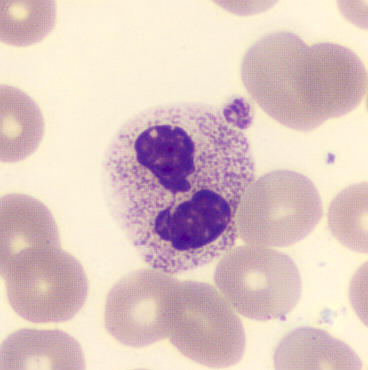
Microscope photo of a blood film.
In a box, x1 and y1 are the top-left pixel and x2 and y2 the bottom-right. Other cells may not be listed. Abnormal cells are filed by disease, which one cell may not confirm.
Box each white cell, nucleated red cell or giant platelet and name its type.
Neutrophil: x1=101 y1=99 x2=255 y2=275